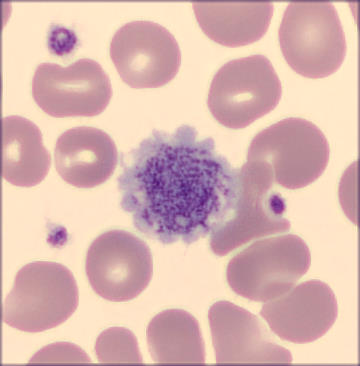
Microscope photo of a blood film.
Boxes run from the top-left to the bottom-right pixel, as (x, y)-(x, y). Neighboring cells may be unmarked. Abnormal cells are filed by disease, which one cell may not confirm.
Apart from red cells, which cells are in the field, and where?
Giant platelet: (118, 125)-(235, 247)